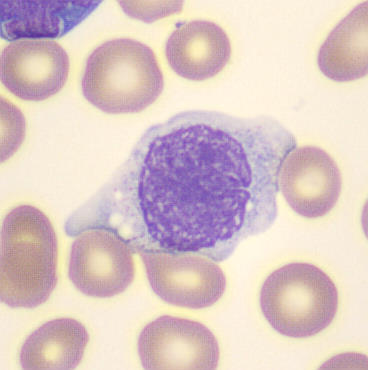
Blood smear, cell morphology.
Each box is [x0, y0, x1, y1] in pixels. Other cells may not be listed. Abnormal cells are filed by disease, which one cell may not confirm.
[77, 109, 288, 264]: monocyte